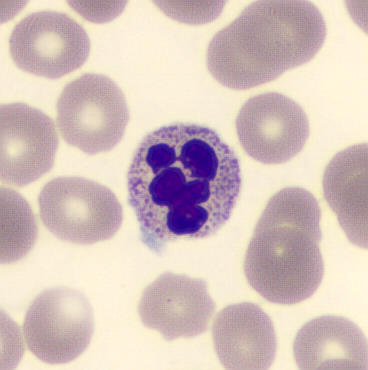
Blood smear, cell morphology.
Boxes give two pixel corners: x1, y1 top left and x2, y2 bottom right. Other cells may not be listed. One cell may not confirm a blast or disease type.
Neutrophil: x1=126 y1=119 x2=243 y2=247